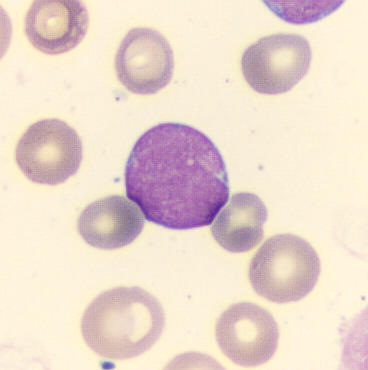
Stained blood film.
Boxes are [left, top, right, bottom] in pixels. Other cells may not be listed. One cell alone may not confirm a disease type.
Lymphoblast: [123, 118, 230, 231]